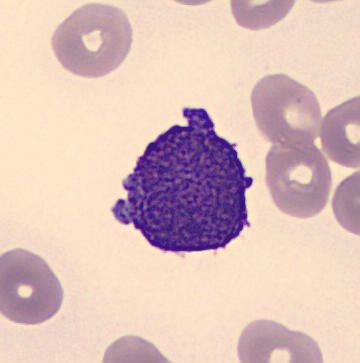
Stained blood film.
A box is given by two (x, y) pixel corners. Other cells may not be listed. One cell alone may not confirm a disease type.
Acute promyelocytic leukemia (AML-M3) cell: (113, 107)-(253, 255)